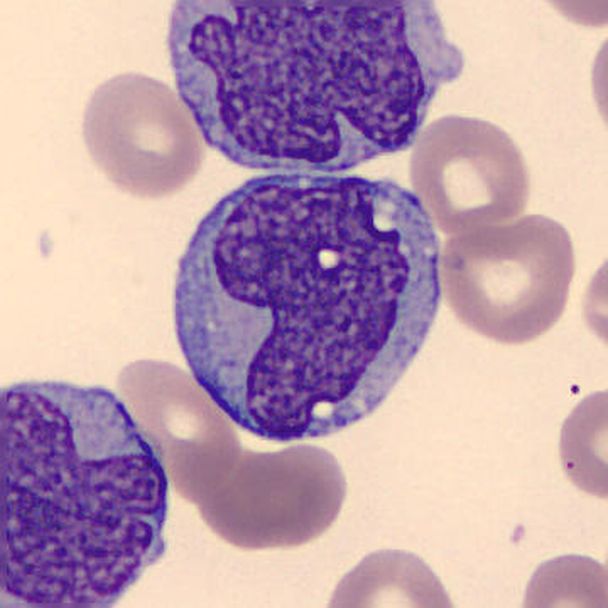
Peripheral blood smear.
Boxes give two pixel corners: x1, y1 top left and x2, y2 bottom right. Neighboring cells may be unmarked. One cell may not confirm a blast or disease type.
x1=167 y1=165 x2=446 y2=444: monoblast